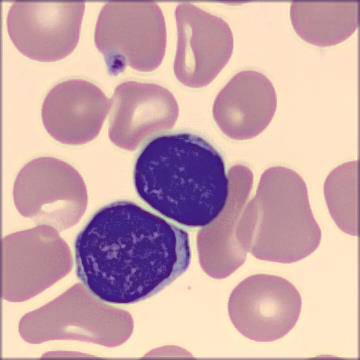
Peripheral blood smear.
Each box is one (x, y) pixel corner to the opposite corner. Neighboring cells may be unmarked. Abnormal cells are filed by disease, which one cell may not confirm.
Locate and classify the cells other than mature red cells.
Chronic lymphocytic leukemia cell: (73, 199) to (190, 305)
Chronic lymphocytic leukemia cell: (134, 128) to (229, 224)